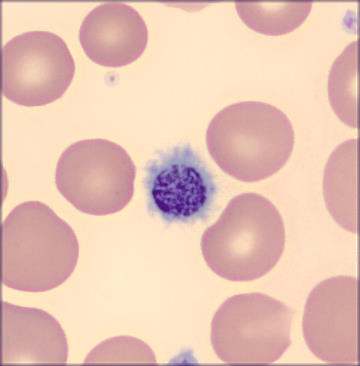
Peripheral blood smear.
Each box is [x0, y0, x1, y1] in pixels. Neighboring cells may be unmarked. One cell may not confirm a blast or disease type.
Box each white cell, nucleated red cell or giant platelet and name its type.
Giant platelet: [142, 144, 216, 225]